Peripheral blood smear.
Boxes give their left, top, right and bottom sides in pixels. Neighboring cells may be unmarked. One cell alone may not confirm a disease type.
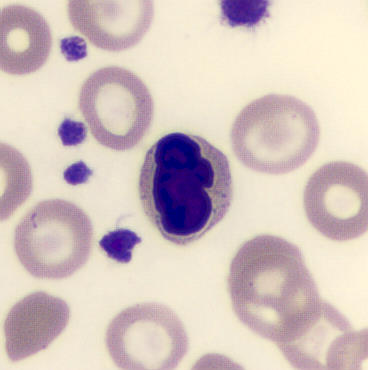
Erythroblast: left=138, top=128, right=234, bottom=246